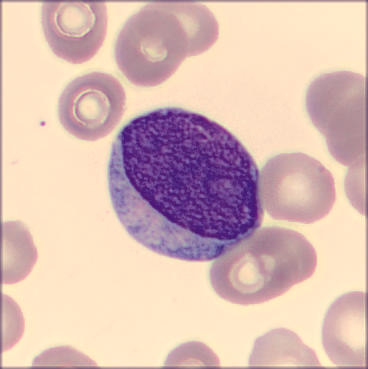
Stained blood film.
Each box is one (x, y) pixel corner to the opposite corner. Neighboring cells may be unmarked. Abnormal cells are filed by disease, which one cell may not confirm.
Myeloblast: (103, 102) to (262, 263)